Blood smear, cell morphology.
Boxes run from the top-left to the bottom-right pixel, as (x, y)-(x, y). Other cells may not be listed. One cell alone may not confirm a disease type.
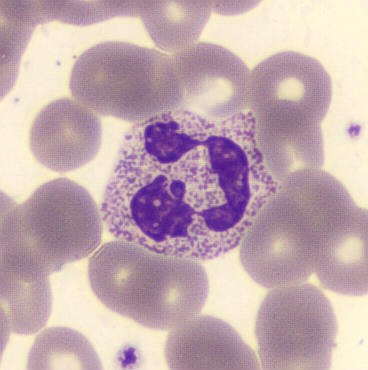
(101, 105)-(273, 261): neutrophil